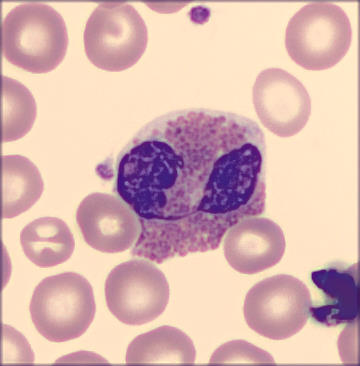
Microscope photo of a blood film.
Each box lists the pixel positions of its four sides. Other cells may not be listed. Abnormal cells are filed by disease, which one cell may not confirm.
Eosinophil: left=114, top=105, right=269, bottom=262
Lysed cell: left=306, top=261, right=359, bottom=327